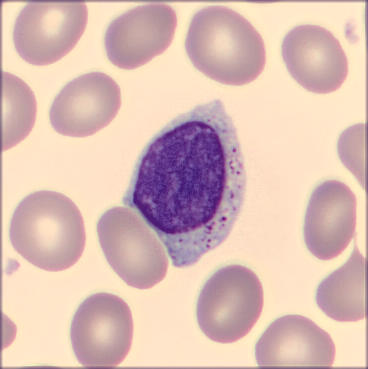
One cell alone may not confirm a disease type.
Peripheral blood smear.
The cell is a large granular lymphocyte.